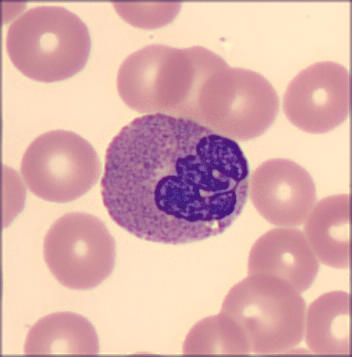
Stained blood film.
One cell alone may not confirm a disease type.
This is an eosinophil.